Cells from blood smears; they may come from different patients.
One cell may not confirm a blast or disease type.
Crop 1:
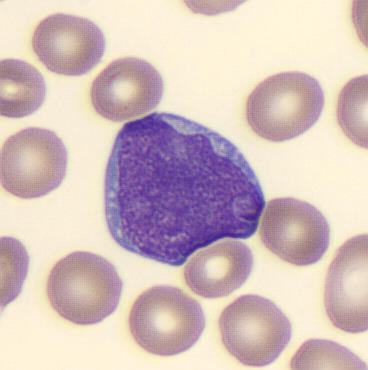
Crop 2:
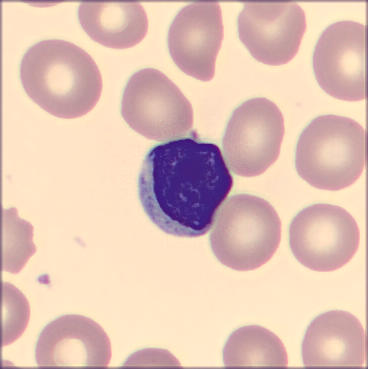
Crop 1: myeloblast
Crop 2: chronic lymphocytic leukemia cell